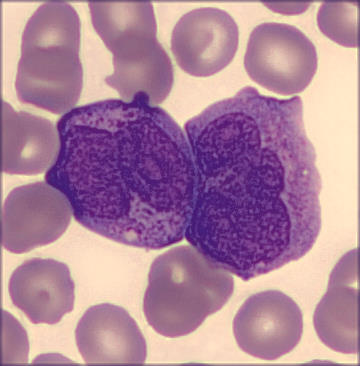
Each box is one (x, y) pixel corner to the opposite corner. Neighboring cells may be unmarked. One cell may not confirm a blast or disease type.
Blood smear, cell morphology.
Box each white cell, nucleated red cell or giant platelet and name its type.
Acute promyelocytic leukemia (AML-M3) cell: (45, 94) to (193, 253)
Acute promyelocytic leukemia (AML-M3) cell: (178, 85) to (322, 280)